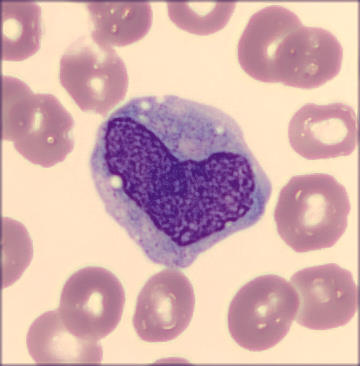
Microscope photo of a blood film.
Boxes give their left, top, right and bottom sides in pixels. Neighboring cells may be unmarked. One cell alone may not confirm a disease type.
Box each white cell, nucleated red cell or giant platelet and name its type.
Monocyte: left=89, top=91, right=270, bottom=269